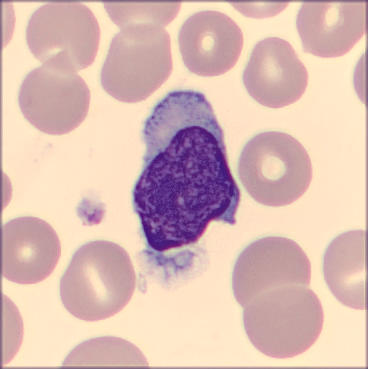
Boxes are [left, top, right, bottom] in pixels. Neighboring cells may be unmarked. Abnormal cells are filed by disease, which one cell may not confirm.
Blood smear, cell morphology.
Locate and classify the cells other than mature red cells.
Chronic lymphocytic leukemia cell: [130, 85, 240, 292]